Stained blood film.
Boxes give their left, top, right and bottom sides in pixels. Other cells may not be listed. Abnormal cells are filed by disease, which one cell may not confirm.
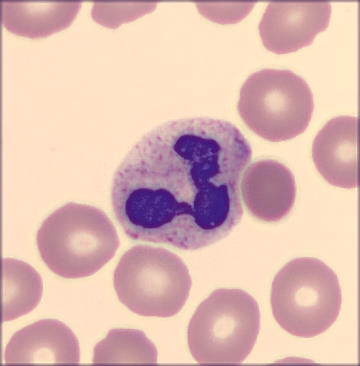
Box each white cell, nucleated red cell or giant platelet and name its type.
Neutrophil: left=109, top=116, right=251, bottom=253